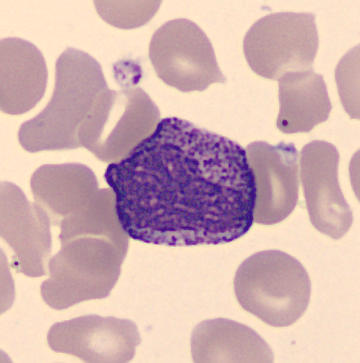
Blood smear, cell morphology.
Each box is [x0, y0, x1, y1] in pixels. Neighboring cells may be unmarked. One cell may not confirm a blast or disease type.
[103, 116, 259, 248]: myelocyte